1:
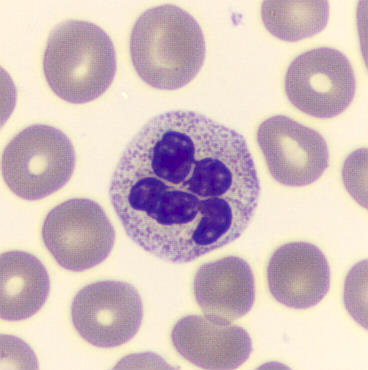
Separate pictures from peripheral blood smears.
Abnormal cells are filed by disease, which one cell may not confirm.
Neutrophil.
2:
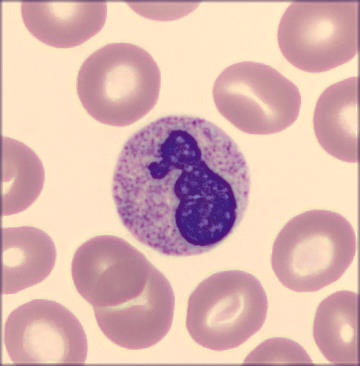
Neutrophil.